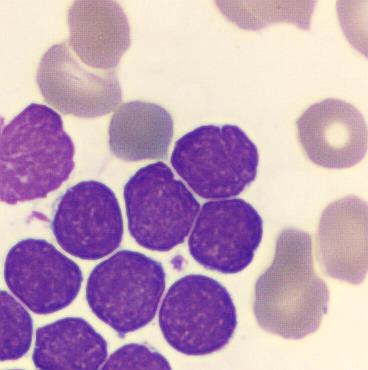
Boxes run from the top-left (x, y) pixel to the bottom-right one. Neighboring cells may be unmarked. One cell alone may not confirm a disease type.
Blood smear, cell morphology.
(0, 110) to (66, 178): lysed cell
(2, 232) to (81, 309): follicular lymphoma cell
(51, 160) to (121, 257): follicular lymphoma cell
(151, 273) to (231, 338): follicular lymphoma cell
(169, 121) to (260, 199): follicular lymphoma cell
(187, 197) to (266, 274): follicular lymphoma cell
6 cells are marked: follicular lymphoma cell (5) and lysed cell (1).